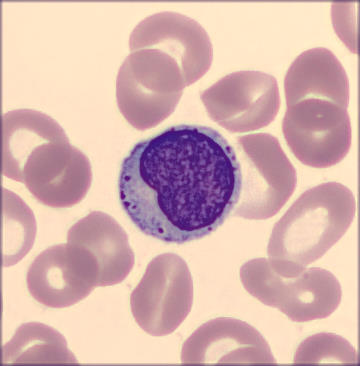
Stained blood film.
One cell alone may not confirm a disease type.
This is a large granular lymphocyte.